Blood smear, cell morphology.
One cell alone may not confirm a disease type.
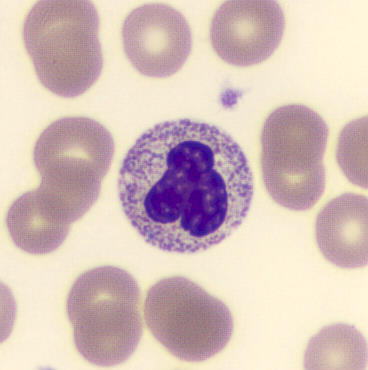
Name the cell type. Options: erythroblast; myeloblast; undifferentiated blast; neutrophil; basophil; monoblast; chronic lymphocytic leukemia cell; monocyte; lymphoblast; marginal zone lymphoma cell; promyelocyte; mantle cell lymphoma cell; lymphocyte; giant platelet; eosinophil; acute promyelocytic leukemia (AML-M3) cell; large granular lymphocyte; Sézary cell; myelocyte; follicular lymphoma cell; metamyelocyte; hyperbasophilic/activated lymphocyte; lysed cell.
Neutrophil.